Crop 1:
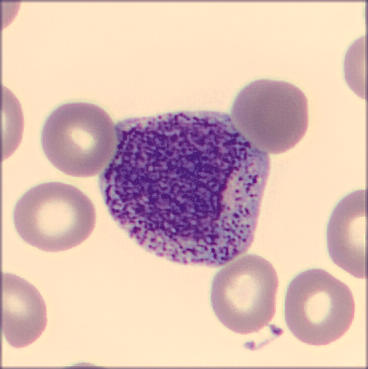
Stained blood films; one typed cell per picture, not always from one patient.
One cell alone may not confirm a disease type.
Myelocyte.
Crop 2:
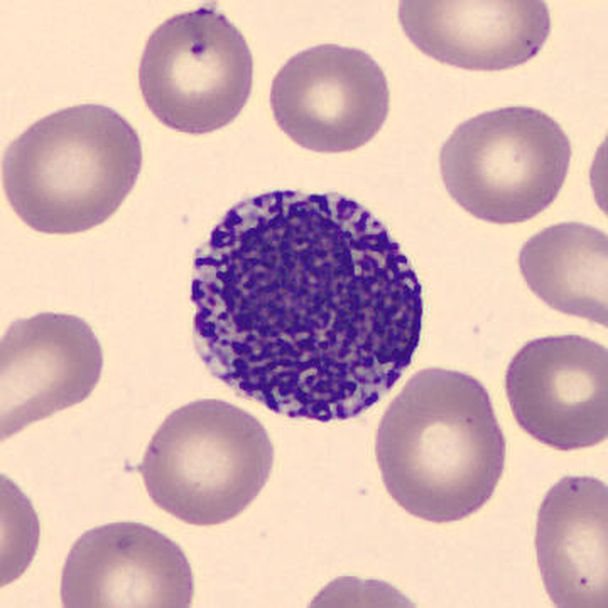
Basophil.
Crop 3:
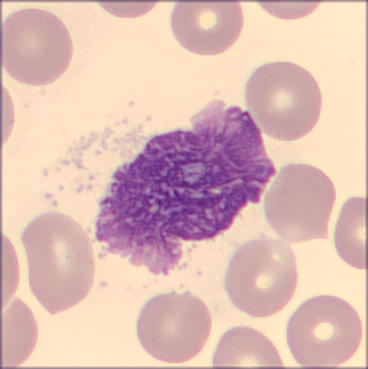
Lysed cell.